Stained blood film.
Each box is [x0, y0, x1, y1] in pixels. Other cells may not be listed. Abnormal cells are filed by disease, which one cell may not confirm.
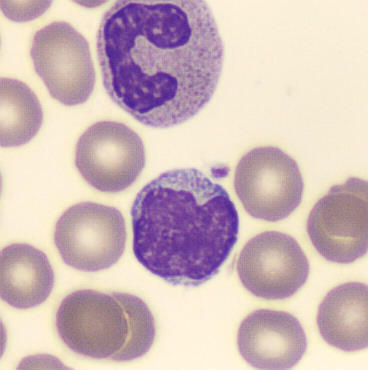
[128, 164, 241, 288]: large granular lymphocyte